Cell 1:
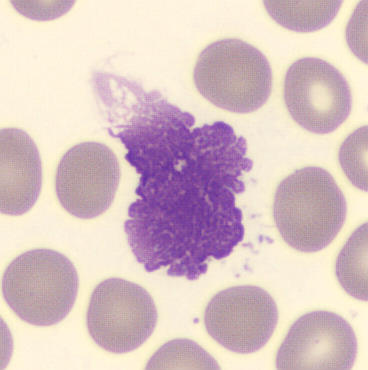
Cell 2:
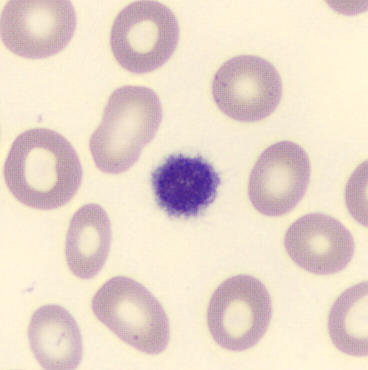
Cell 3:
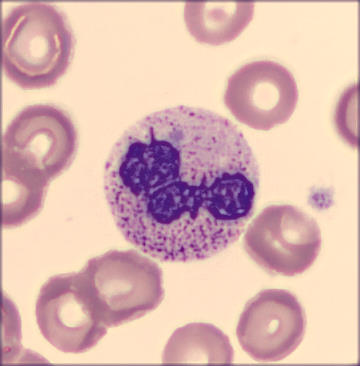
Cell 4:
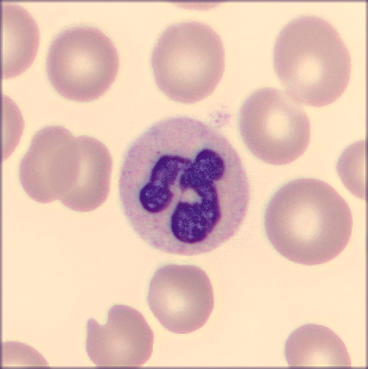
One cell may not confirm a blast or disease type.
Separate pictures from peripheral blood smears.
Cell 1: lysed cell
Cell 2: giant platelet
Cell 3: neutrophil
Cell 4: neutrophil